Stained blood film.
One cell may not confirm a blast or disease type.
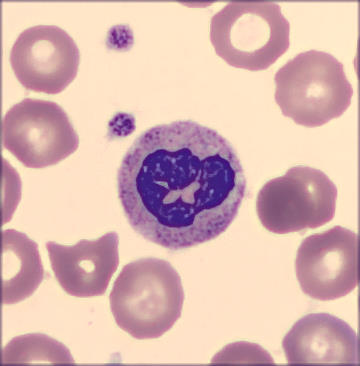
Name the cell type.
Neutrophil.